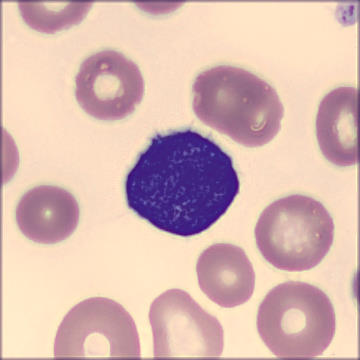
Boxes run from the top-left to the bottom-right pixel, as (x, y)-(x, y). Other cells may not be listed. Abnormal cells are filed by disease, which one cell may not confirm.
Stained blood film.
Undifferentiated blast: (123, 127)-(240, 237)